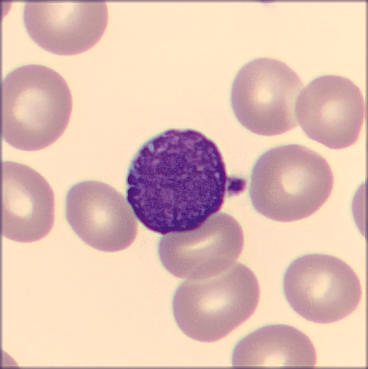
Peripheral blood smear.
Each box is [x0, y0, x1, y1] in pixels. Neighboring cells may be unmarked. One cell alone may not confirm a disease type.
[124, 125, 225, 234]: lymphoblast